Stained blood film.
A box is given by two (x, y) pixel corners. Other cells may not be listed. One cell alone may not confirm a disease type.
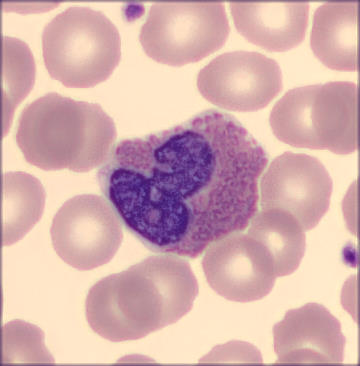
Eosinophil: (100, 109)-(266, 258)